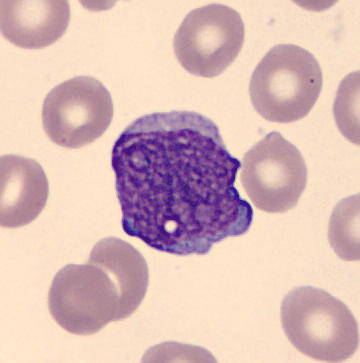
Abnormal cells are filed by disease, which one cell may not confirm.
Stained blood film.
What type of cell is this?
The cell is a lymphoblast.